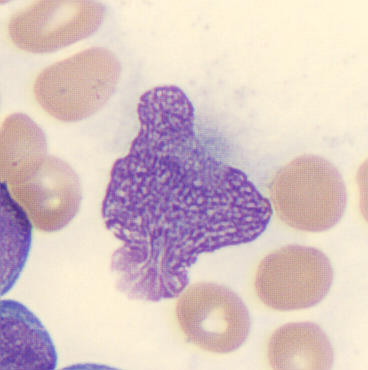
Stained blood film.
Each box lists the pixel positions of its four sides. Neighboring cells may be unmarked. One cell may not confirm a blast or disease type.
Lysed cell: left=96, top=83, right=272, bottom=305